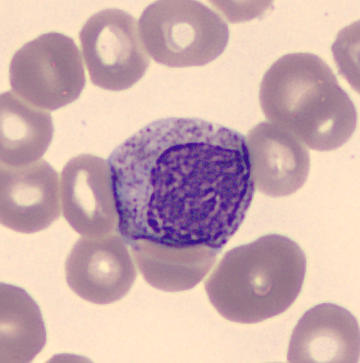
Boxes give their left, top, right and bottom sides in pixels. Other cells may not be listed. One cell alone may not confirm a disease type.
Stained blood film.
left=107, top=115, right=255, bottom=290: myelocyte